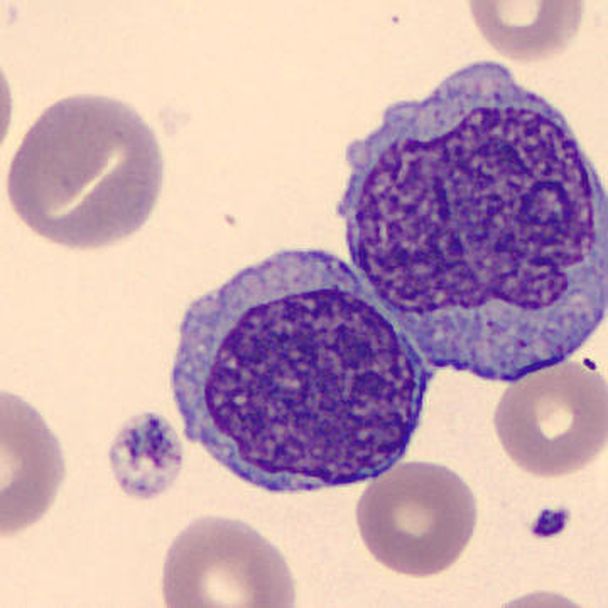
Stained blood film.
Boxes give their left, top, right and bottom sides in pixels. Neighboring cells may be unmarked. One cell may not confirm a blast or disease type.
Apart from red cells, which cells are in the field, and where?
Monoblast: left=168, top=249, right=431, bottom=495
Monoblast: left=336, top=61, right=607, bottom=381